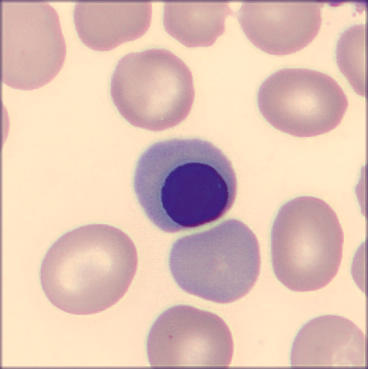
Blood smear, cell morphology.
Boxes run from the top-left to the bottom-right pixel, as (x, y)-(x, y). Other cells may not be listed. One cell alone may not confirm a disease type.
Erythroblast: (131, 135)-(237, 232)